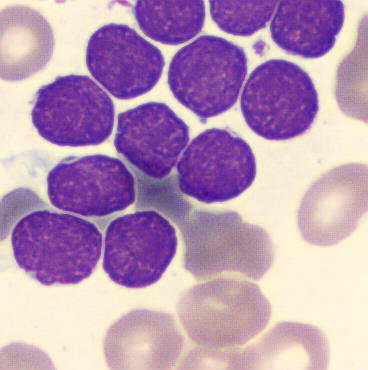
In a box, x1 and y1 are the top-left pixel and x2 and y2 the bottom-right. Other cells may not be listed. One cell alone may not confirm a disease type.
Peripheral blood smear.
7 cells are marked: follicular lymphoma cell (7).
x1=7 y1=208 x2=104 y2=287: follicular lymphoma cell
x1=24 y1=68 x2=116 y2=141: follicular lymphoma cell
x1=46 y1=151 x2=133 y2=216: follicular lymphoma cell
x1=102 y1=210 x2=177 y2=289: follicular lymphoma cell
x1=167 y1=34 x2=249 y2=111: follicular lymphoma cell
x1=172 y1=117 x2=274 y2=197: follicular lymphoma cell
x1=233 y1=49 x2=325 y2=134: follicular lymphoma cell